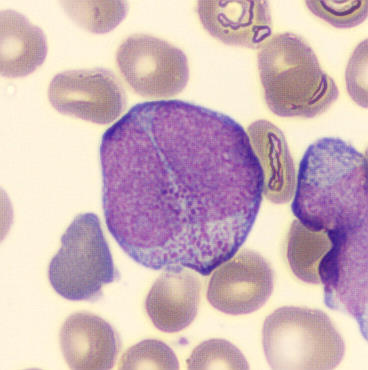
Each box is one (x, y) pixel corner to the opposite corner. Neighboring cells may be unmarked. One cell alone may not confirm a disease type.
Stained blood film.
Acute promyelocytic leukemia (AML-M3) cell: (95, 95) to (266, 280)